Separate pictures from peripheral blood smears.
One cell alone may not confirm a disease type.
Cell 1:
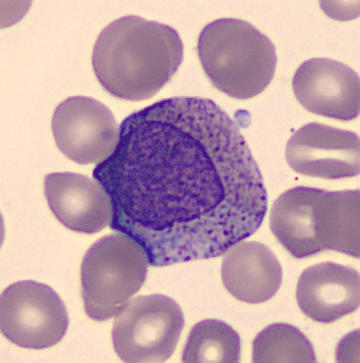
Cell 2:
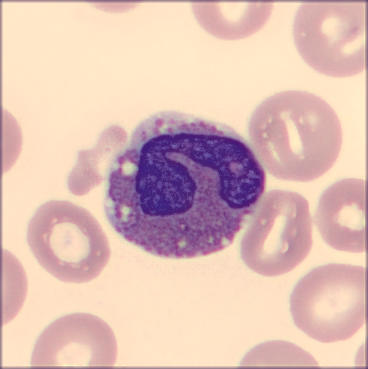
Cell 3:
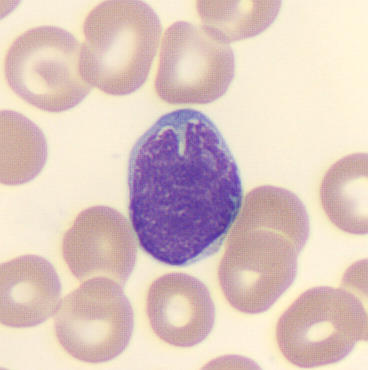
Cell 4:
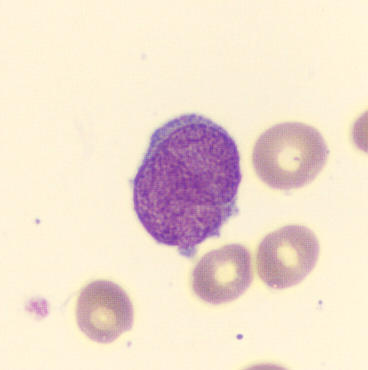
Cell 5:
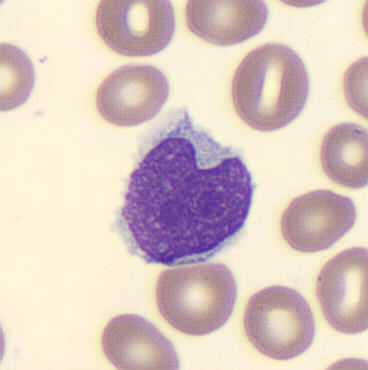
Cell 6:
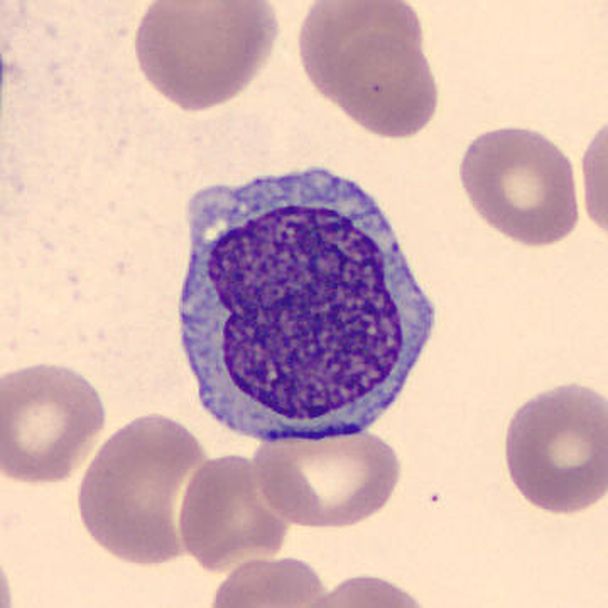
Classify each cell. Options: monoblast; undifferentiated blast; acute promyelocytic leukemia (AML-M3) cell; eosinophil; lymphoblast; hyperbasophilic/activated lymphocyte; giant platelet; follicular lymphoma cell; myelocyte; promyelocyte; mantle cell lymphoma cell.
Cell 1: promyelocyte
Cell 2: eosinophil
Cell 3: lymphoblast
Cell 4: acute promyelocytic leukemia (AML-M3) cell
Cell 5: mantle cell lymphoma cell
Cell 6: monoblast